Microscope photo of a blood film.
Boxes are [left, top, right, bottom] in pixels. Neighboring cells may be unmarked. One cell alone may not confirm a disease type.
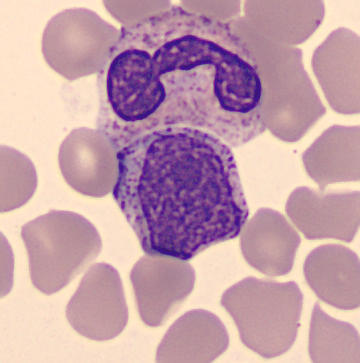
[108, 126, 250, 258]: myelocyte